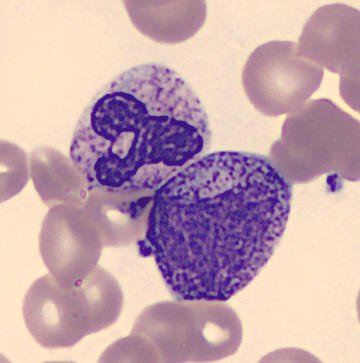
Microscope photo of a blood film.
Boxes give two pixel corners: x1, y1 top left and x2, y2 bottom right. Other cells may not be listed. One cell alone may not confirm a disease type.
x1=142 y1=150 x2=293 y2=303: promyelocyte